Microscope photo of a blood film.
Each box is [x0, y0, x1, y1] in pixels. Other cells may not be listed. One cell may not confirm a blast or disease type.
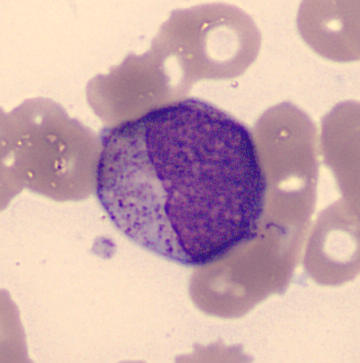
Myelocyte: [91, 97, 266, 270]